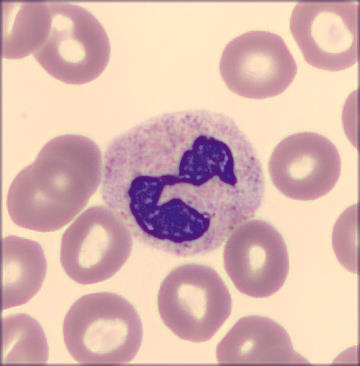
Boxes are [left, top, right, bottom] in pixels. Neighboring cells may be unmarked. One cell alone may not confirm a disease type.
Blood smear, cell morphology.
Neutrophil: [101, 106, 264, 257]